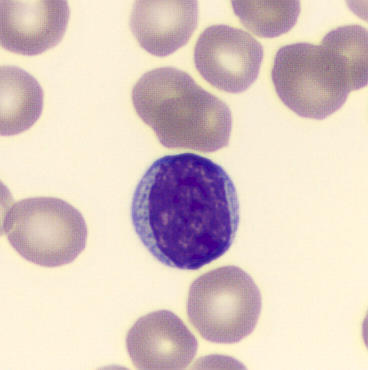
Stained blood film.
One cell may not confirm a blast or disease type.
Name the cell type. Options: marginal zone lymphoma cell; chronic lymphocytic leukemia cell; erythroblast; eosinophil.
Marginal zone lymphoma cell.